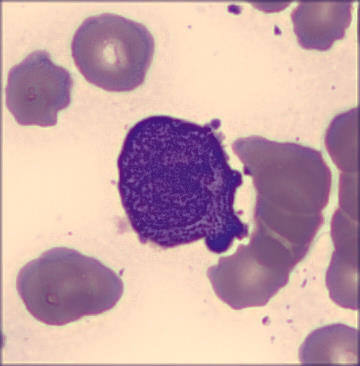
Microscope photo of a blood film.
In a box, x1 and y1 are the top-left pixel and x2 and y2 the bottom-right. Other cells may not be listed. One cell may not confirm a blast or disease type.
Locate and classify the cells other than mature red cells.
Acute promyelocytic leukemia (AML-M3) cell: x1=115 y1=112 x2=242 y2=252